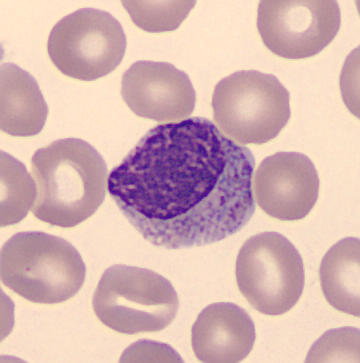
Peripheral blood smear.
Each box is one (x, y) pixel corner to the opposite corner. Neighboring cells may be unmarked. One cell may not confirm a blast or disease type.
(106, 115) to (257, 252): myelocyte